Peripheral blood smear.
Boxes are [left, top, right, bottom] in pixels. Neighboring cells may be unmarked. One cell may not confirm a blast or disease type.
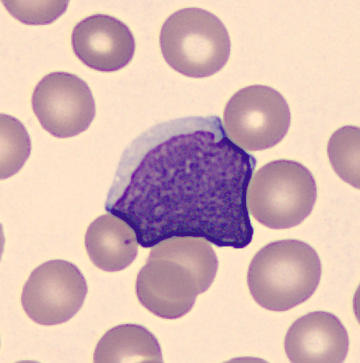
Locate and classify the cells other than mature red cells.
Lymphoblast: [103, 115, 257, 253]